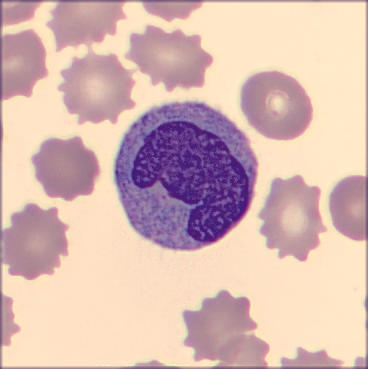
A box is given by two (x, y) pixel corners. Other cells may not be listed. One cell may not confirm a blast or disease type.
Peripheral blood smear.
Monocyte: (111, 98)-(259, 254)